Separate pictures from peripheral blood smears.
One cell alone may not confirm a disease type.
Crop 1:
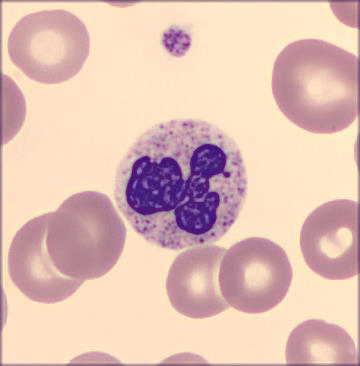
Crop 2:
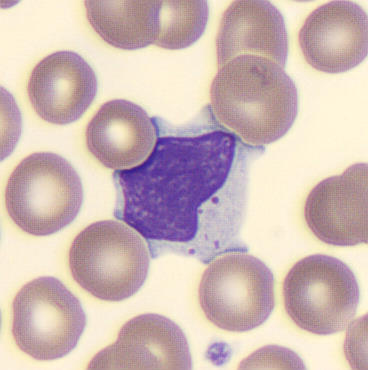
Crop 1: neutrophil
Crop 2: large granular lymphocyte